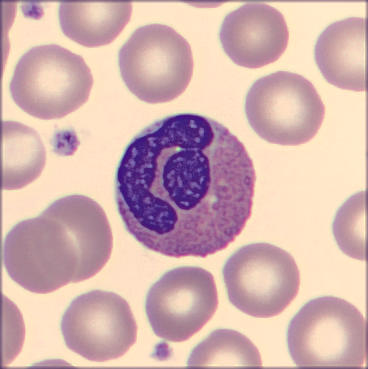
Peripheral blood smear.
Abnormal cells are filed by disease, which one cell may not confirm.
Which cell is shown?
This is an eosinophil.